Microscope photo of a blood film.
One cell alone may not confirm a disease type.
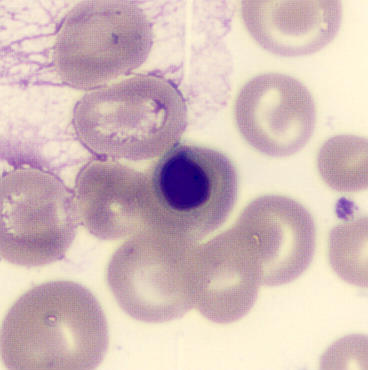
This is an erythroblast.